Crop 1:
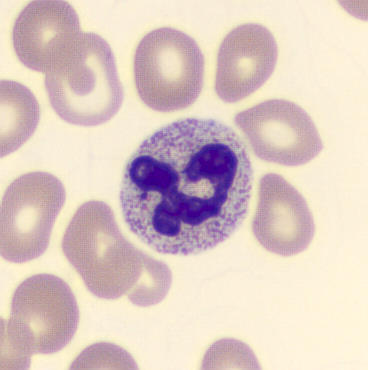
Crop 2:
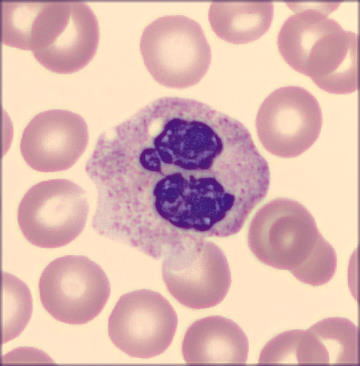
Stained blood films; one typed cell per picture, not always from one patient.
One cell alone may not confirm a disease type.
Crop 1: neutrophil
Crop 2: neutrophil